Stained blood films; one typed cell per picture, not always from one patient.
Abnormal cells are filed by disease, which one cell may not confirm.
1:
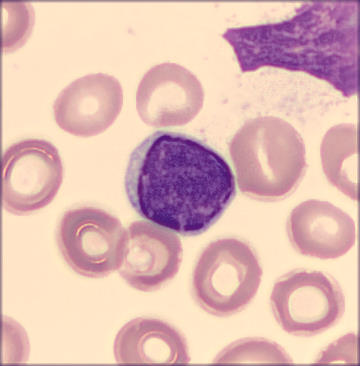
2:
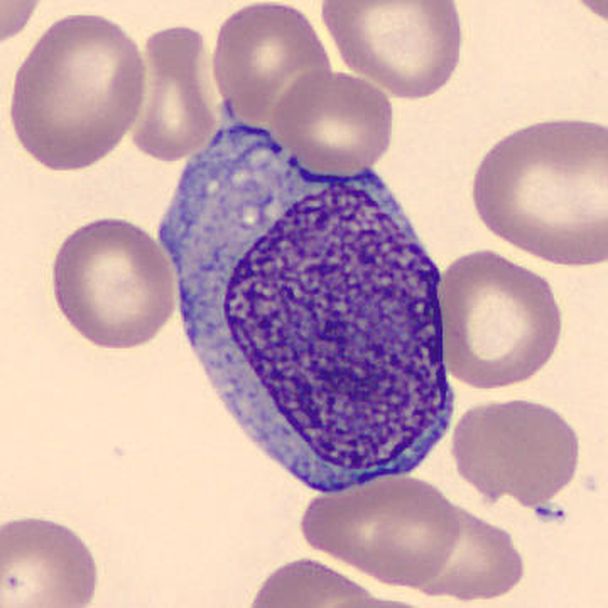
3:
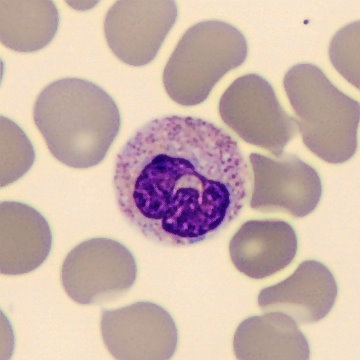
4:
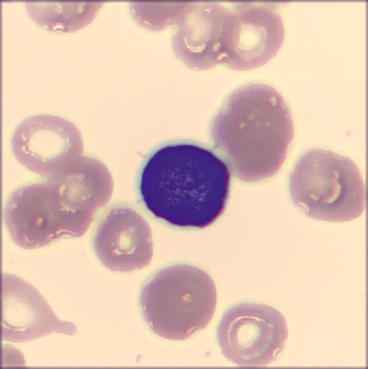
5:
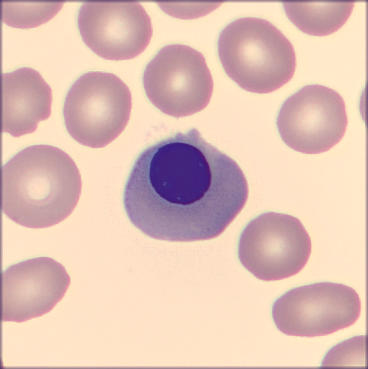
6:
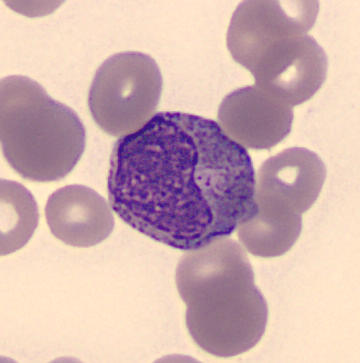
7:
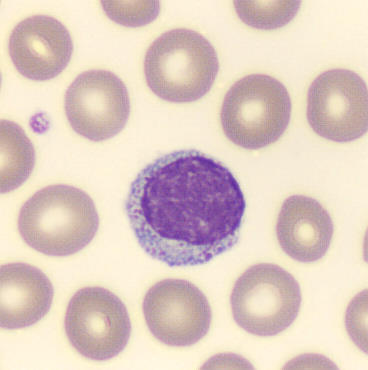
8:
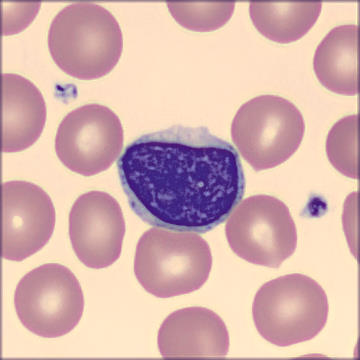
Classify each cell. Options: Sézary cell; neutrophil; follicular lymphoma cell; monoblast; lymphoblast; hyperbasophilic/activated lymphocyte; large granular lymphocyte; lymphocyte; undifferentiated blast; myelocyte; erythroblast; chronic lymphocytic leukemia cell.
1: chronic lymphocytic leukemia cell
2: monoblast
3: neutrophil
4: lymphoblast
5: erythroblast
6: myelocyte
7: large granular lymphocyte
8: chronic lymphocytic leukemia cell